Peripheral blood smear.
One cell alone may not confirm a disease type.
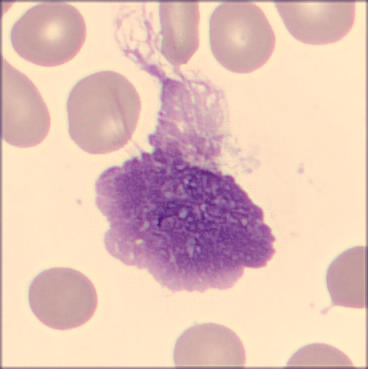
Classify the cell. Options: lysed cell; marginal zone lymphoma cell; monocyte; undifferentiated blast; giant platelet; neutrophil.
The cell is a lysed cell.